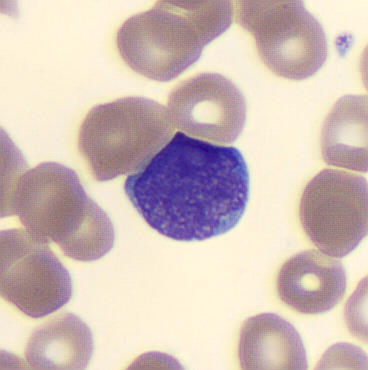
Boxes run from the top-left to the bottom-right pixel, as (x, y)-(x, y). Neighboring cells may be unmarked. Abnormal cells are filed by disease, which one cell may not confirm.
Peripheral blood smear.
(124, 128)-(255, 243): undifferentiated blast